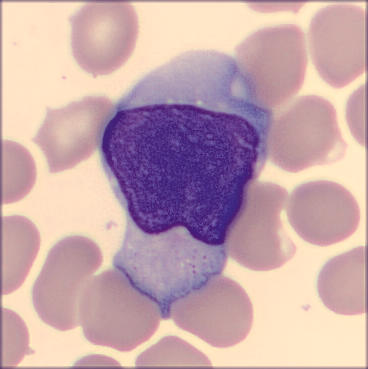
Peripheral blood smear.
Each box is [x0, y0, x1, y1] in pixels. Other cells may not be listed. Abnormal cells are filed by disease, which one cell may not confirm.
Hyperbasophilic/activated lymphocyte: [98, 46, 273, 304]